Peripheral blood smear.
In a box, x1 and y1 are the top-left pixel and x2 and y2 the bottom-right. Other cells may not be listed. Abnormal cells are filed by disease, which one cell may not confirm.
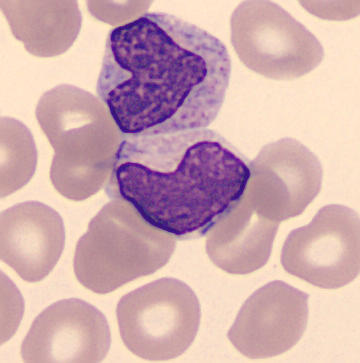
x1=96 y1=9 x2=231 y2=138: metamyelocyte
x1=109 y1=123 x2=253 y2=239: metamyelocyte